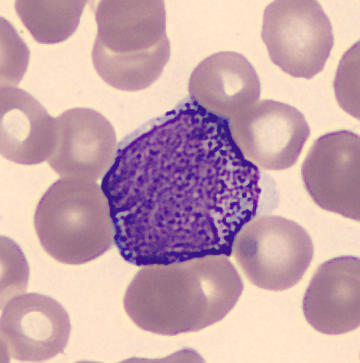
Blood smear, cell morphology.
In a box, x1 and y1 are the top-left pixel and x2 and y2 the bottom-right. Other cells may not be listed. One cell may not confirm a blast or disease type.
Promyelocyte: x1=99 y1=96 x2=263 y2=268